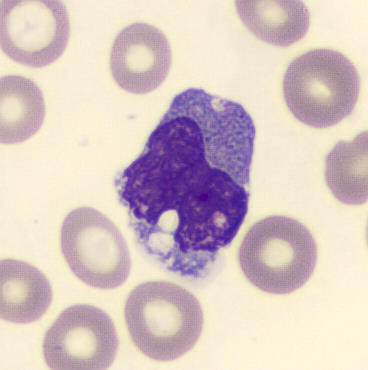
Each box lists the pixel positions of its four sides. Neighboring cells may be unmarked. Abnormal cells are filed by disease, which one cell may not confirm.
Stained blood film.
left=113, top=86, right=260, bottom=285: monocyte